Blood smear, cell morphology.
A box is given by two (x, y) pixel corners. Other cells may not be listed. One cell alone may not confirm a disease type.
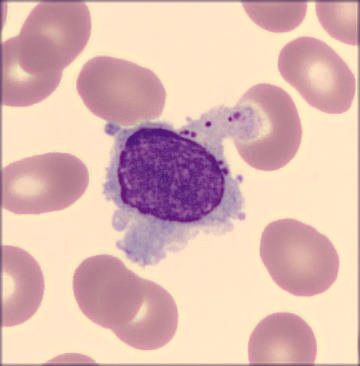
Large granular lymphocyte: (103, 118)-(240, 265)